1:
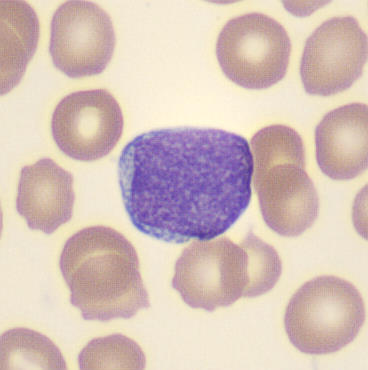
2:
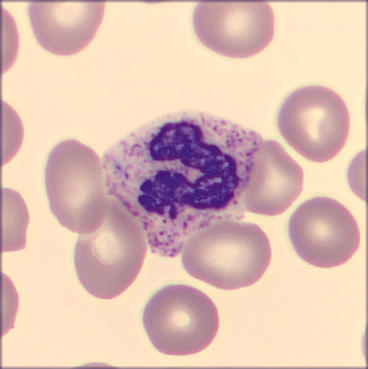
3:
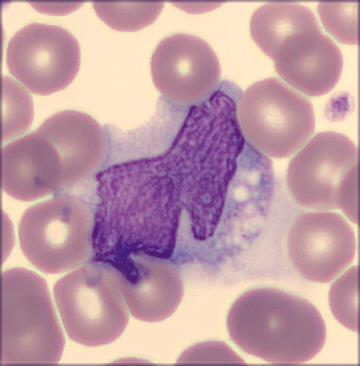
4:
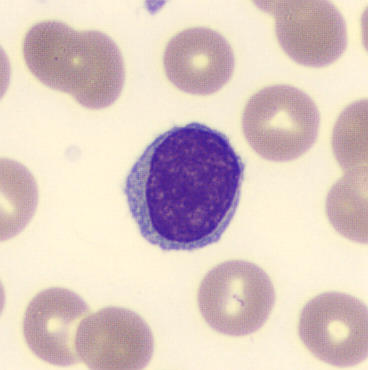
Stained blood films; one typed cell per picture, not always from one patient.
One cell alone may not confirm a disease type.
1: undifferentiated blast
2: neutrophil
3: monocyte
4: marginal zone lymphoma cell